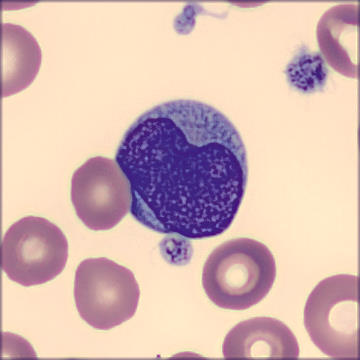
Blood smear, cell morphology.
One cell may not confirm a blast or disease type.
Classified as a myeloblast.